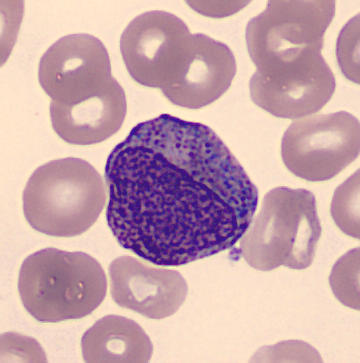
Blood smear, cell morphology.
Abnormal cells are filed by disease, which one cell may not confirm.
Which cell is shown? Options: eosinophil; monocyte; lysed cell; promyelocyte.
This is a promyelocyte.